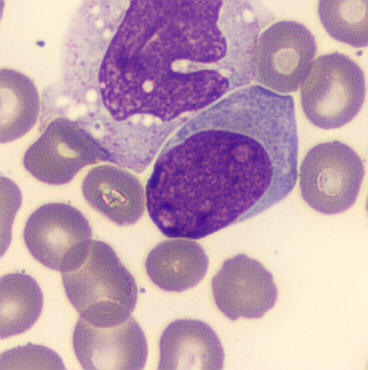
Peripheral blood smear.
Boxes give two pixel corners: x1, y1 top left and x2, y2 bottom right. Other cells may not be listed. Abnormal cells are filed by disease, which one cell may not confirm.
Monocyte: x1=61 y1=0 x2=252 y2=133
Undifferentiated blast: x1=139 y1=78 x2=295 y2=232